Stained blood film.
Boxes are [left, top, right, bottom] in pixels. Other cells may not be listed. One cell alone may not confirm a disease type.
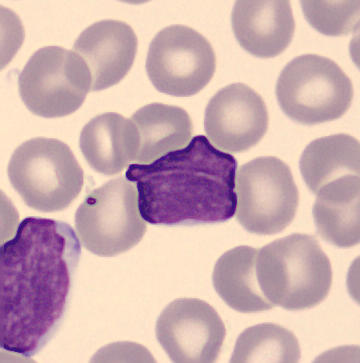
Follicular lymphoma cell: [128, 134, 238, 228]